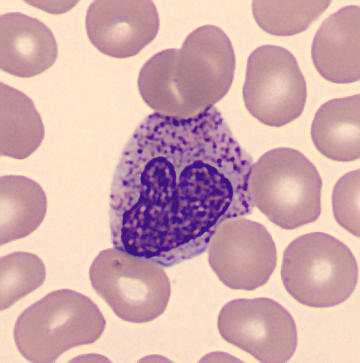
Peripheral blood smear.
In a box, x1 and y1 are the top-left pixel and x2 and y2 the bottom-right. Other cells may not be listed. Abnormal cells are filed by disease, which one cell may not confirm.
Metamyelocyte: x1=104 y1=102 x2=252 y2=269